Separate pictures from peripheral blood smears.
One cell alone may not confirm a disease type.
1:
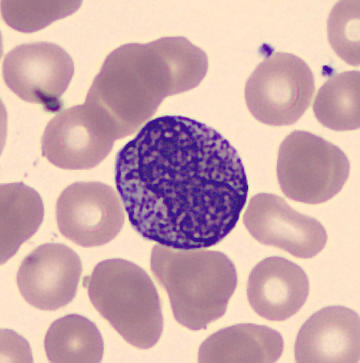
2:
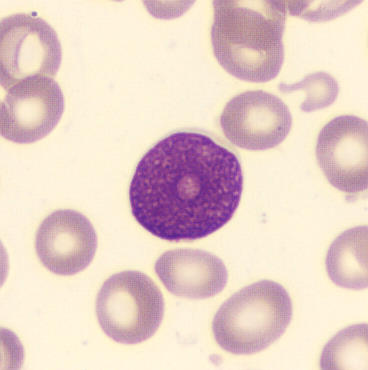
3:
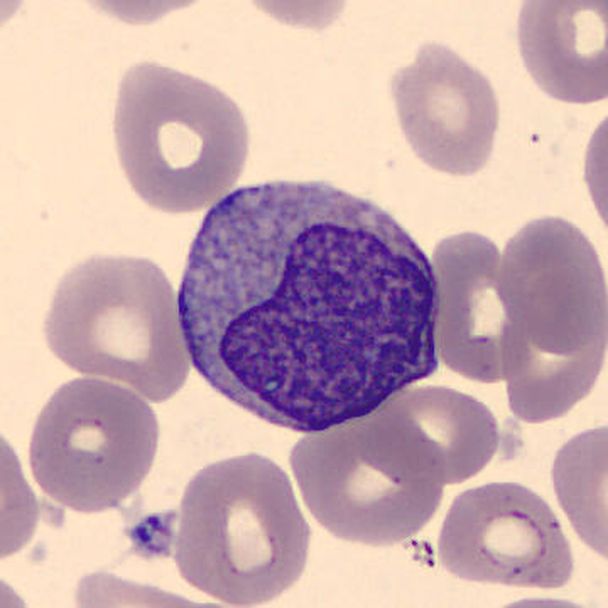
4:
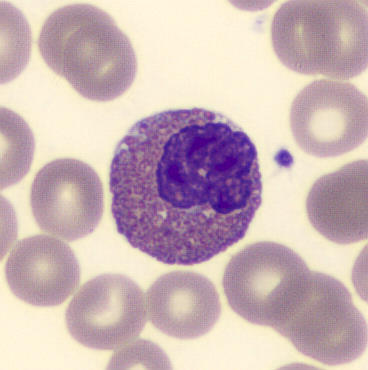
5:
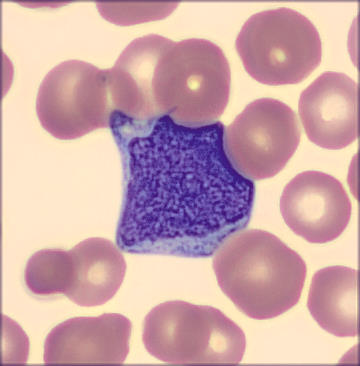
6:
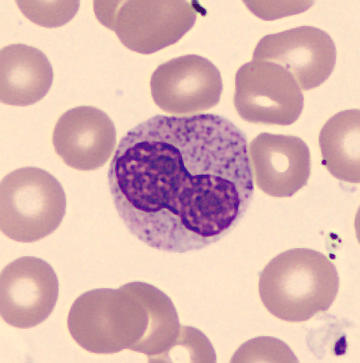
1: metamyelocyte
2: lymphoblast
3: myelocyte
4: eosinophil
5: undifferentiated blast
6: metamyelocyte